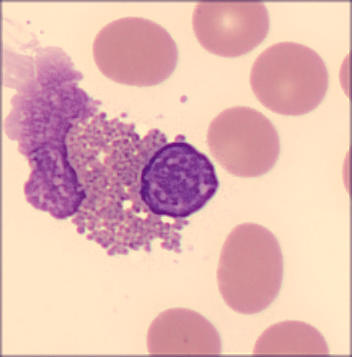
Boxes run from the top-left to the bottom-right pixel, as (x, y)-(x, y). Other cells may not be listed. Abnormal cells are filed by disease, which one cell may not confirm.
Microscope photo of a blood film.
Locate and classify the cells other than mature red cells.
Eosinophil: (14, 78)-(216, 258)